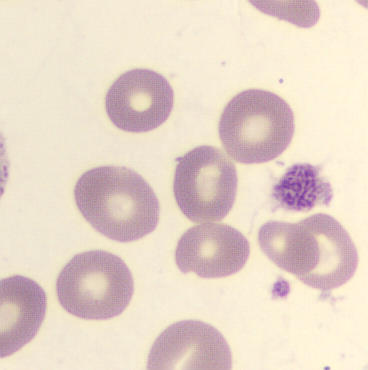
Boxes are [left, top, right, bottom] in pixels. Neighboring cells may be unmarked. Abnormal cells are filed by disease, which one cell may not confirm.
Stained blood film.
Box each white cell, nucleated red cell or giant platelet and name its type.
Giant platelet: [267, 161, 330, 216]